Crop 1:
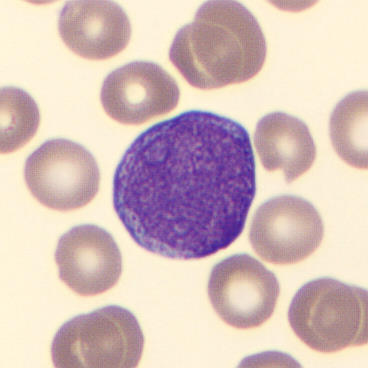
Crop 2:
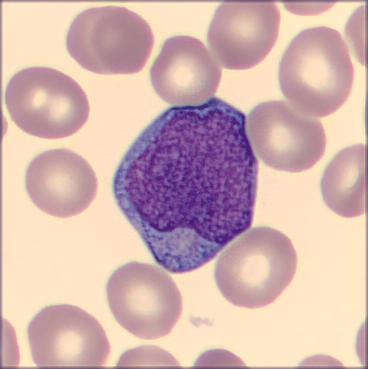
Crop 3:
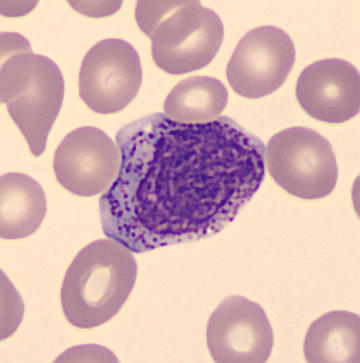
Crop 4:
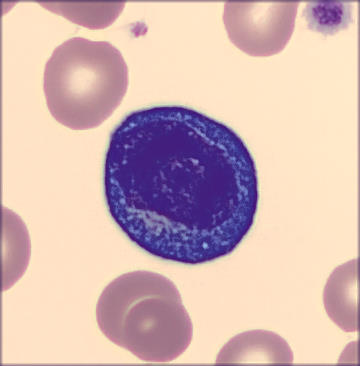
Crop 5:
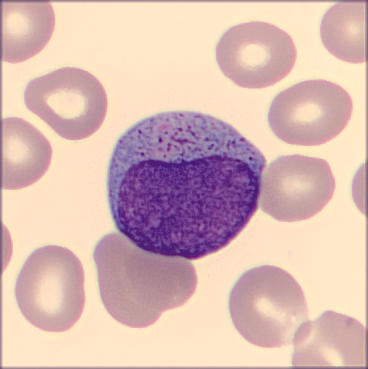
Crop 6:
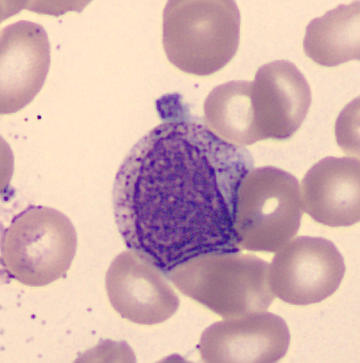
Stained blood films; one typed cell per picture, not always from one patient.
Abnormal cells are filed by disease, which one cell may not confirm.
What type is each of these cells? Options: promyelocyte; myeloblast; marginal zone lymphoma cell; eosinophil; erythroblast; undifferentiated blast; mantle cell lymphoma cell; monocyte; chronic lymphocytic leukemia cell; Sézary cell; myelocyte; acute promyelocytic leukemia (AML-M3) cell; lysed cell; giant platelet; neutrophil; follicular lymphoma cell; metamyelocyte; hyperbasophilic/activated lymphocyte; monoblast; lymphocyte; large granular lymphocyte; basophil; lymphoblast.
Crop 1: acute promyelocytic leukemia (AML-M3) cell
Crop 2: myeloblast
Crop 3: myelocyte
Crop 4: hyperbasophilic/activated lymphocyte
Crop 5: myeloblast
Crop 6: myelocyte